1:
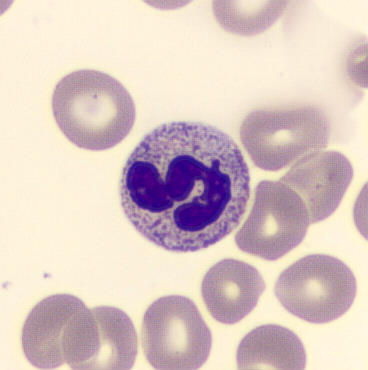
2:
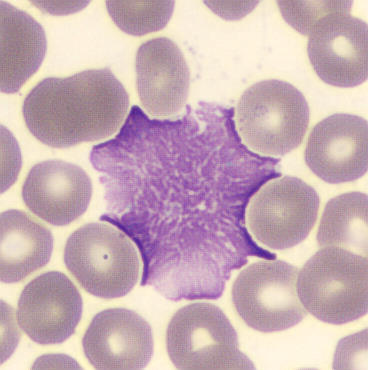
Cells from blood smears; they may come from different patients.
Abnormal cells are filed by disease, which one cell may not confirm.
1: neutrophil
2: lysed cell